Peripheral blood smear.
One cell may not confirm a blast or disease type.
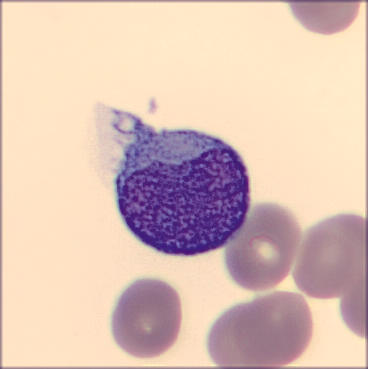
This is a myeloblast.